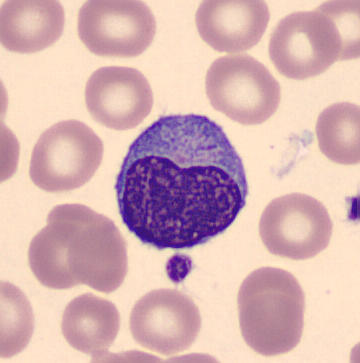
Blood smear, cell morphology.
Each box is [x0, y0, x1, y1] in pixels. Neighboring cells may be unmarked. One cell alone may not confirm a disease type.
[112, 112, 250, 253]: hyperbasophilic/activated lymphocyte